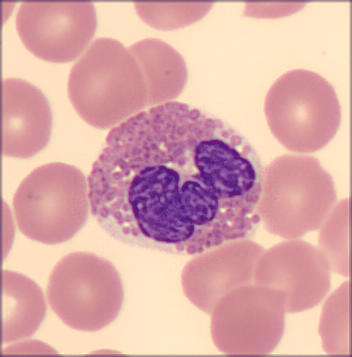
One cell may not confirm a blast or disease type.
Microscope photo of a blood film.
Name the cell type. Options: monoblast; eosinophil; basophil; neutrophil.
Eosinophil.